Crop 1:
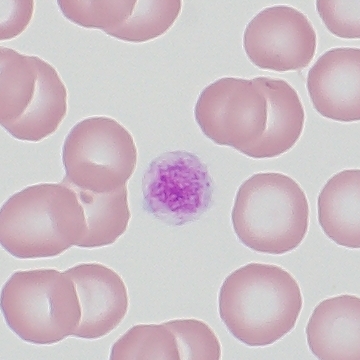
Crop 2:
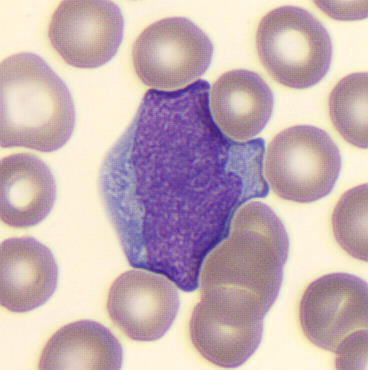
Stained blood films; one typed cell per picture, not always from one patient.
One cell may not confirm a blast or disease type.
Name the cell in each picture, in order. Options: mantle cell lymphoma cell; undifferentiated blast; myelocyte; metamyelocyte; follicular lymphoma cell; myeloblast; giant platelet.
Crop 1: giant platelet
Crop 2: myeloblast